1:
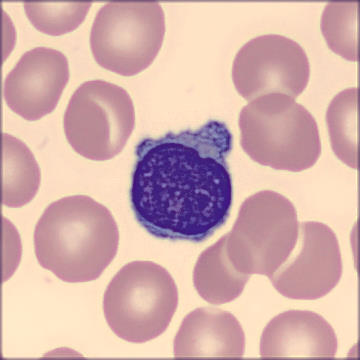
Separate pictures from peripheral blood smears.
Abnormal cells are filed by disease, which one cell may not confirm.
Lymphocyte.
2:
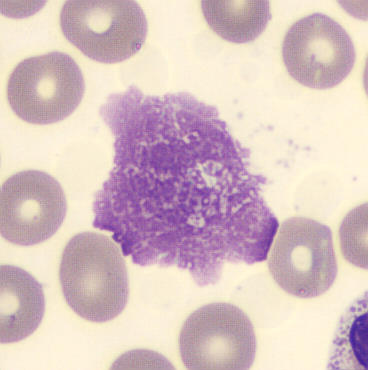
Lysed cell.
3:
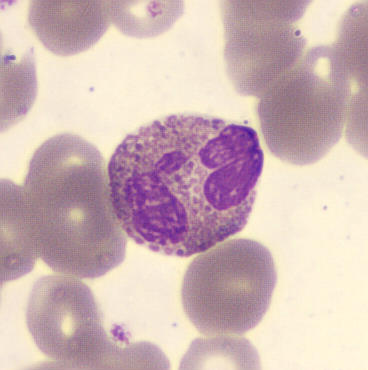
Eosinophil.